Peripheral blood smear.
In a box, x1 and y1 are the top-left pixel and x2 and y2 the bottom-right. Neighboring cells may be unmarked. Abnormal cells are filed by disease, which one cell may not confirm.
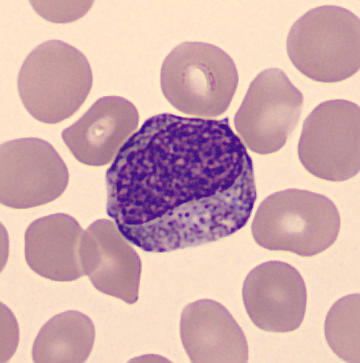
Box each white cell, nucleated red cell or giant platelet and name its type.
Myelocyte: x1=103 y1=111 x2=258 y2=255